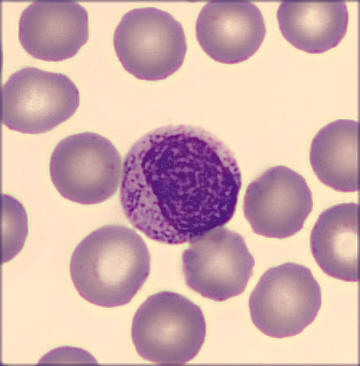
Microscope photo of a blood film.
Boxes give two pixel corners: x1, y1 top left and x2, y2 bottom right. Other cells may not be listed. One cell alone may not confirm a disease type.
Myelocyte: x1=119 y1=123 x2=242 y2=247